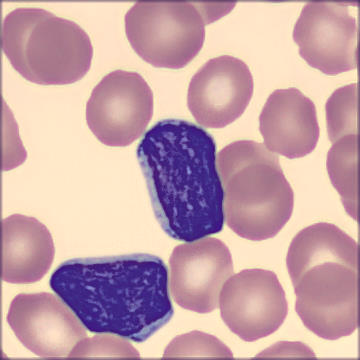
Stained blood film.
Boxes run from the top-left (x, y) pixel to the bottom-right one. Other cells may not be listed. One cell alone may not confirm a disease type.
Chronic lymphocytic leukemia cell: (52, 249) to (172, 342)
Chronic lymphocytic leukemia cell: (136, 117) to (223, 242)